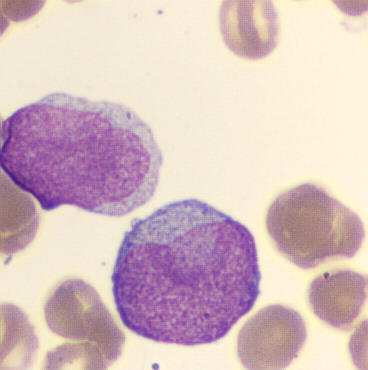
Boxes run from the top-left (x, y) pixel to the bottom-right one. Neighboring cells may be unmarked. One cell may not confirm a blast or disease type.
Microscope photo of a blood film.
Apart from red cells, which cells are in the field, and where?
Acute promyelocytic leukemia (AML-M3) cell: (0, 87) to (168, 220)
Acute promyelocytic leukemia (AML-M3) cell: (108, 194) to (264, 348)